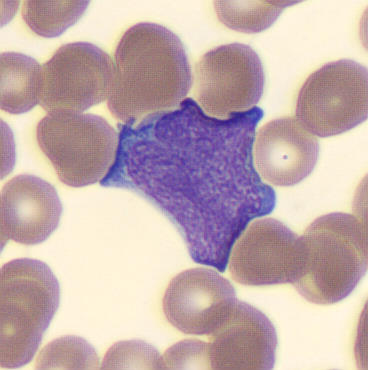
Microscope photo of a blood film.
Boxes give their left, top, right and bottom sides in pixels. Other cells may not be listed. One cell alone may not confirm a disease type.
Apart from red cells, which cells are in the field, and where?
Myeloblast: left=102, top=95, right=278, bottom=274